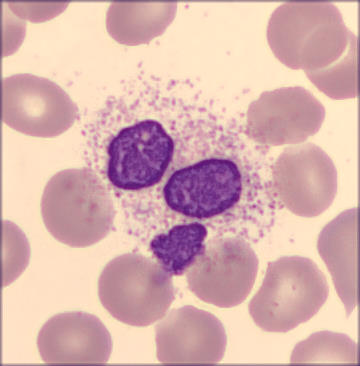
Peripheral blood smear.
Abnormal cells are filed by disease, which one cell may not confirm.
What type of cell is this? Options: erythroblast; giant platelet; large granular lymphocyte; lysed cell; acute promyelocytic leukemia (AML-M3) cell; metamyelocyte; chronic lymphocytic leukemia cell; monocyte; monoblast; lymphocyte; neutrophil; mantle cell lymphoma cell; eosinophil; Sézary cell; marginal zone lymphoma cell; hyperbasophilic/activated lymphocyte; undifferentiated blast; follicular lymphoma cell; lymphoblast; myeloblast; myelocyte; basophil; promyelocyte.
Lysed cell.